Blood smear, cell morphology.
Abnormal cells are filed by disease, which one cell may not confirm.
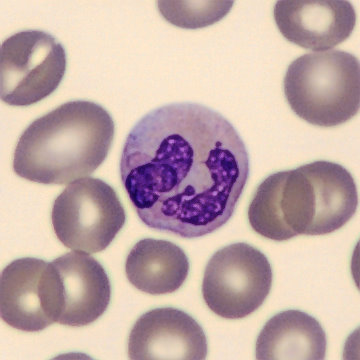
Classified as a neutrophil.